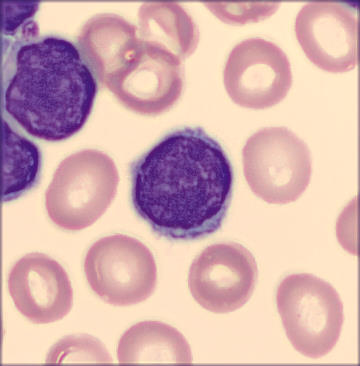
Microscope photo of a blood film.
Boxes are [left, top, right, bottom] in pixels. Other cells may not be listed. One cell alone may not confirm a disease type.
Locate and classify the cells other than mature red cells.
Chronic lymphocytic leukemia cell: [10, 39, 114, 134]
Chronic lymphocytic leukemia cell: [128, 123, 235, 242]